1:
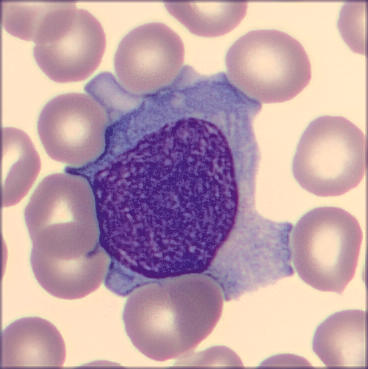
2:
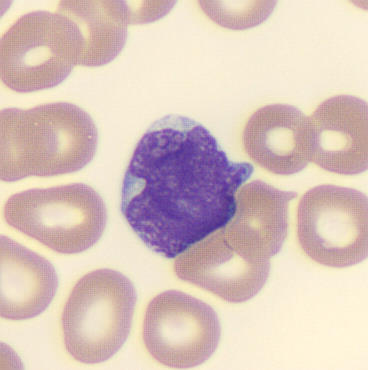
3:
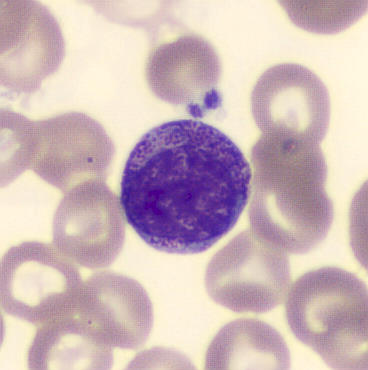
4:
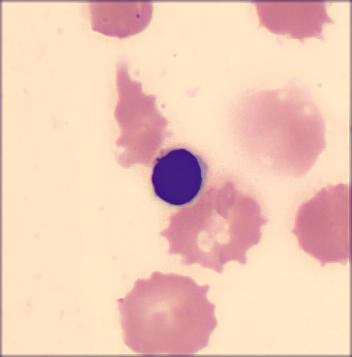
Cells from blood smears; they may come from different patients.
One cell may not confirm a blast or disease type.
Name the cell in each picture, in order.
1: hyperbasophilic/activated lymphocyte
2: lymphoblast
3: myelocyte
4: erythroblast